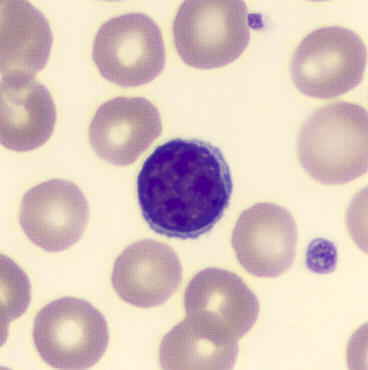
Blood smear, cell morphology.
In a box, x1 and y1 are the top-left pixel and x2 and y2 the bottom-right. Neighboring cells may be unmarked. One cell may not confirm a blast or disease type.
x1=134 y1=136 x2=235 y2=241: marginal zone lymphoma cell